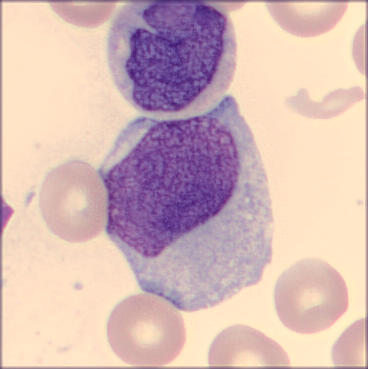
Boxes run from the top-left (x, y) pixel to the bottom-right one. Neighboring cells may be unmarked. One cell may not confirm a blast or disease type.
Peripheral blood smear.
Monocyte: (73, 7) to (235, 94)
Monoblast: (94, 97) to (272, 313)